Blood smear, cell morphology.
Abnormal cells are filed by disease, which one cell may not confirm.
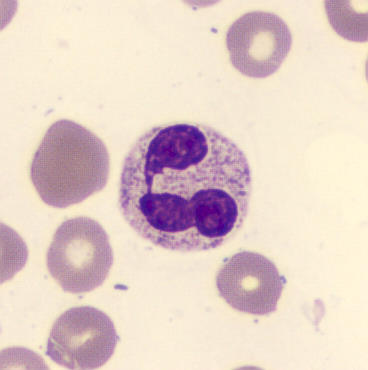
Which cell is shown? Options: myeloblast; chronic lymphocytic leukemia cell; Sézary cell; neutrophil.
The cell is a neutrophil.